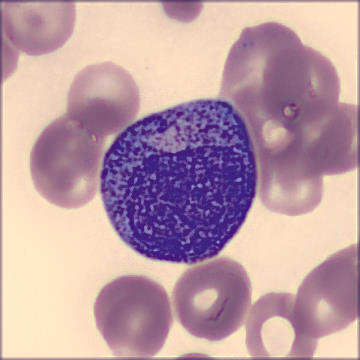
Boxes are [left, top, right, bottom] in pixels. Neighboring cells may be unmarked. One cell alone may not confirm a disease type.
Stained blood film.
Promyelocyte: [98, 97, 259, 265]